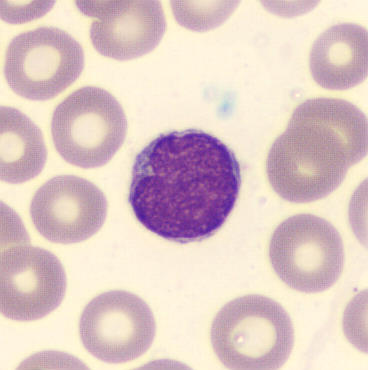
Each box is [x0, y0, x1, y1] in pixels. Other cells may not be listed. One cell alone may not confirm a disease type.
Stained blood film.
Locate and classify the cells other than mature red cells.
Mantle cell lymphoma cell: [127, 126, 243, 244]